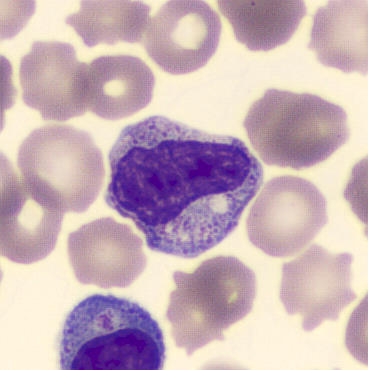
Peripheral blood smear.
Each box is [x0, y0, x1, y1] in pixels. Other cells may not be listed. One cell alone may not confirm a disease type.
Metamyelocyte: [104, 113, 265, 261]